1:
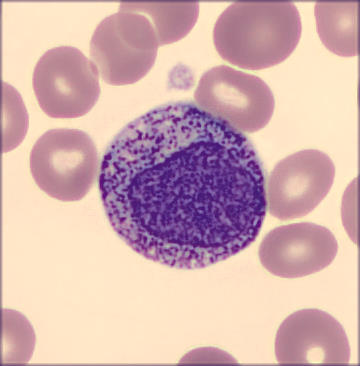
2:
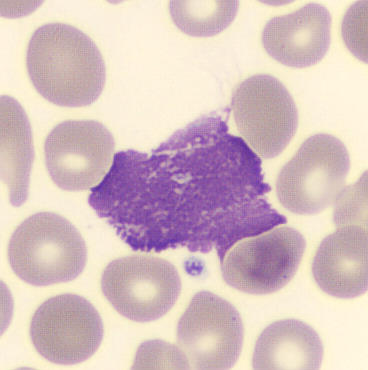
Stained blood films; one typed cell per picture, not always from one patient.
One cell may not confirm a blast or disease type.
1: myelocyte
2: lysed cell